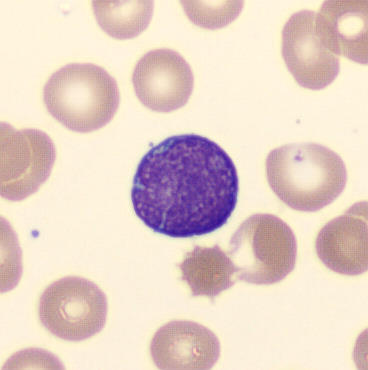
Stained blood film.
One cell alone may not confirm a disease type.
This is a lymphoblast.